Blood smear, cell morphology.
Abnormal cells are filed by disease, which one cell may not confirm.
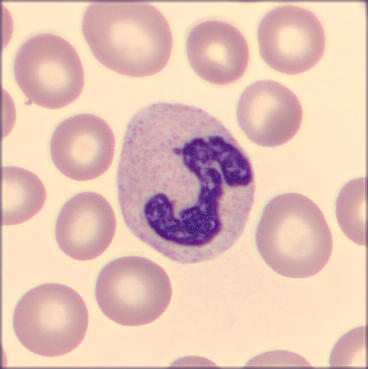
Neutrophil.